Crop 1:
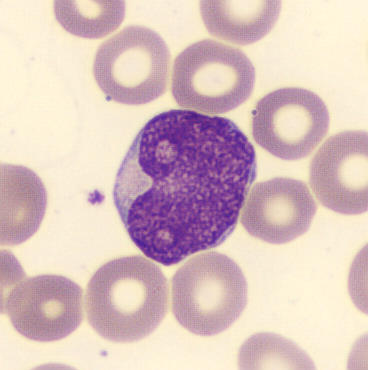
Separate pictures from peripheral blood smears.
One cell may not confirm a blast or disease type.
Monoblast.
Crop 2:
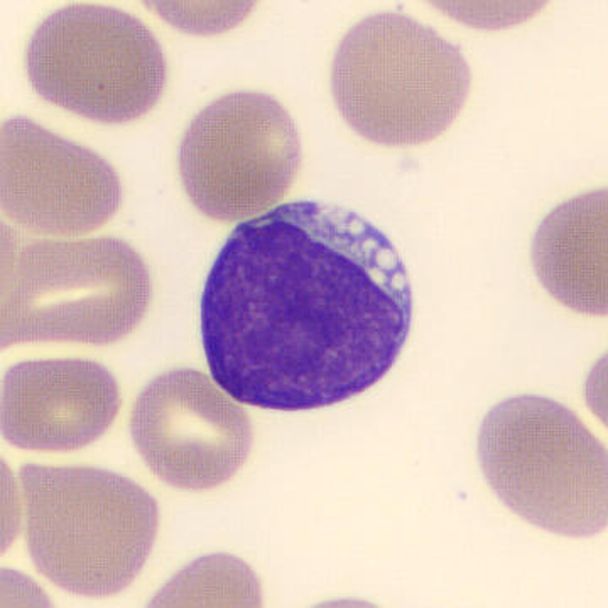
Undifferentiated blast.